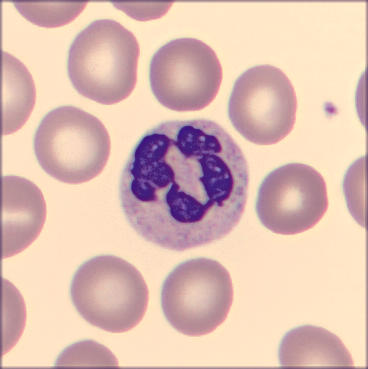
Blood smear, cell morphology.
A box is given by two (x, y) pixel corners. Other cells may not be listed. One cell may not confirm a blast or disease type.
Neutrophil: (118, 115)-(249, 253)